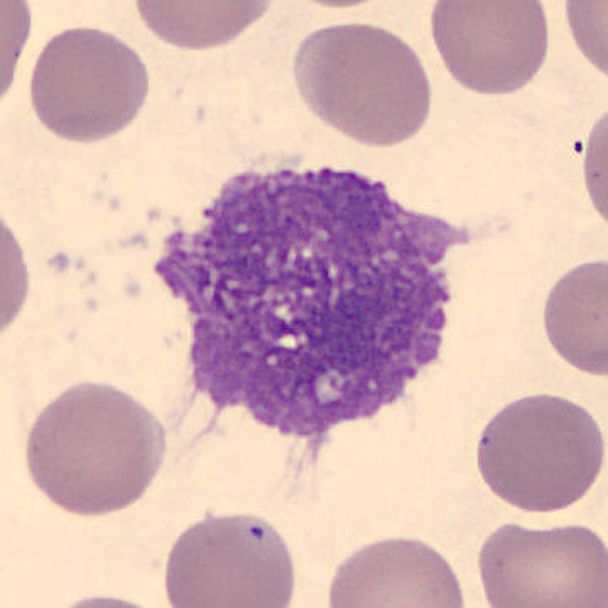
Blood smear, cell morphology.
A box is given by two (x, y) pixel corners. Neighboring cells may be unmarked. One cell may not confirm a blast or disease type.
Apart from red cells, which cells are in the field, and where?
Lysed cell: (158, 160)-(459, 441)